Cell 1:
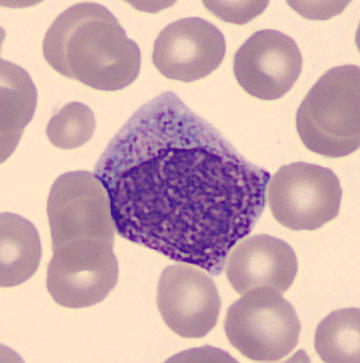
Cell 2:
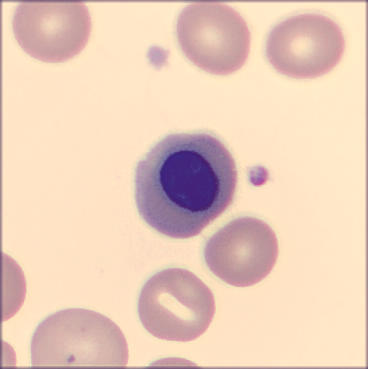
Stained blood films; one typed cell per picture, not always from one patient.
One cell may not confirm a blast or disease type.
Cell 1: myelocyte
Cell 2: erythroblast